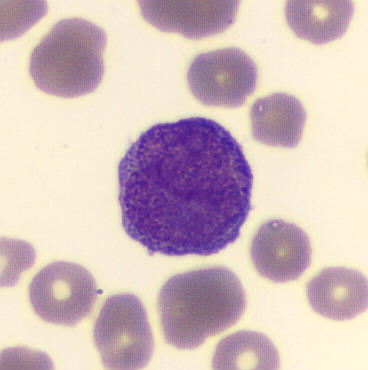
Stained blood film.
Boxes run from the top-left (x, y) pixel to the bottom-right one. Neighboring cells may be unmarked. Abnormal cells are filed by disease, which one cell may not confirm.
(114, 115) to (257, 261): acute promyelocytic leukemia (AML-M3) cell